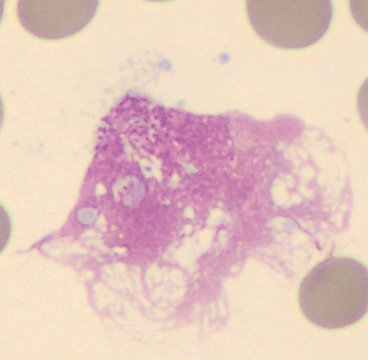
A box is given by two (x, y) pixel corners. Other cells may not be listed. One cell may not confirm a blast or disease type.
Stained blood film.
Lysed cell: (42, 91)-(354, 349)